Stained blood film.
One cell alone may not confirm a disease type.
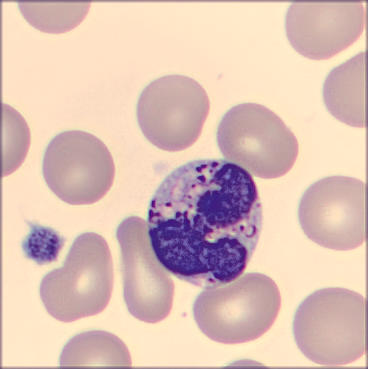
Classified as a basophil.